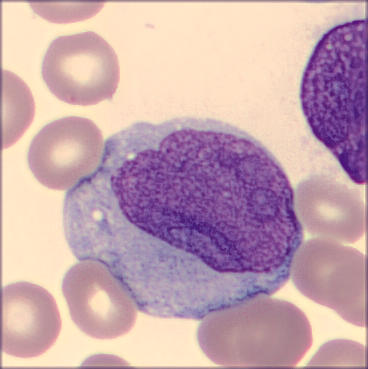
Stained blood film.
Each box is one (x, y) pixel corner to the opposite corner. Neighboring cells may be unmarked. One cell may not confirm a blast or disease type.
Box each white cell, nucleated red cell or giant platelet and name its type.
Monoblast: (64, 113) to (301, 322)
Lysed cell: (294, 17) to (368, 181)